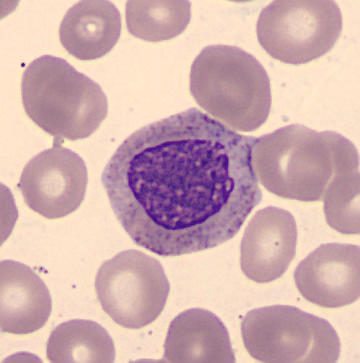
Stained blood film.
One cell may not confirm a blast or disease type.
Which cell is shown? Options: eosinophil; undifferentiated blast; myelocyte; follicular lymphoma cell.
Myelocyte.